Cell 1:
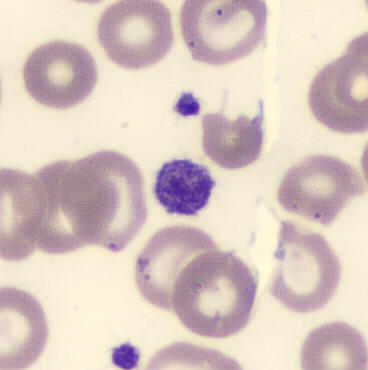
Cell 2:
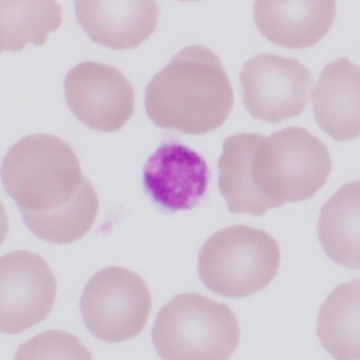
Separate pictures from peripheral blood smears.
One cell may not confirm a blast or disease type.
Cell 1: giant platelet
Cell 2: giant platelet